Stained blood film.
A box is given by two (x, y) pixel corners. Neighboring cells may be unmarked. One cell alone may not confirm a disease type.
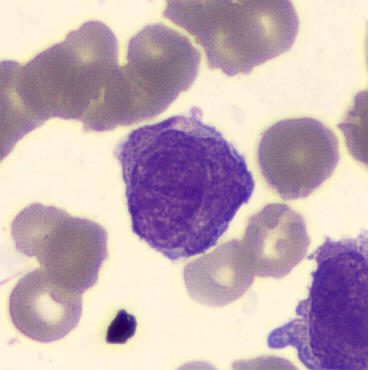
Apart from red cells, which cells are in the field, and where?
Acute promyelocytic leukemia (AML-M3) cell: (114, 110)-(255, 262)
Acute promyelocytic leukemia (AML-M3) cell: (255, 222)-(359, 370)